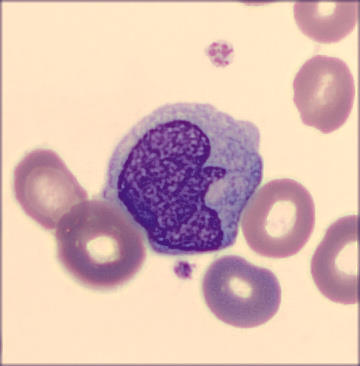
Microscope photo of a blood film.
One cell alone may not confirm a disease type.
Classified as a monocyte.